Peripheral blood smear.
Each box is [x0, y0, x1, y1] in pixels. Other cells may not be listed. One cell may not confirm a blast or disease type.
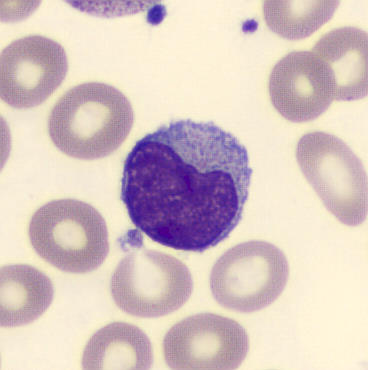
Lymphocyte: [118, 115, 256, 253]